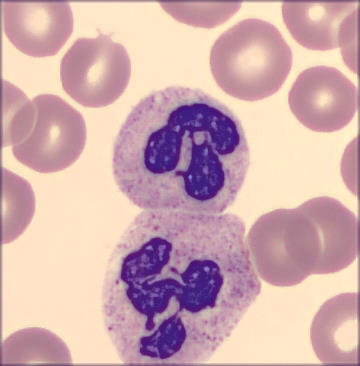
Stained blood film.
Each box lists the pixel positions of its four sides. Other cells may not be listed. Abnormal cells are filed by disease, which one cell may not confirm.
left=111, top=83, right=251, bottom=218: neutrophil